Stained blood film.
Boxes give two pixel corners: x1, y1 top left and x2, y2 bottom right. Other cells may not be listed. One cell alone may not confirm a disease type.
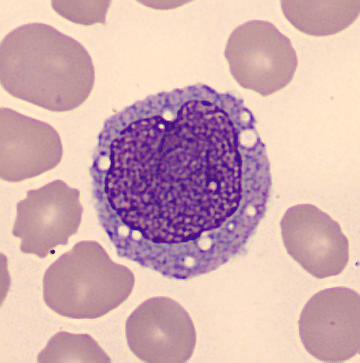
Monoblast: x1=88 y1=77 x2=273 y2=283